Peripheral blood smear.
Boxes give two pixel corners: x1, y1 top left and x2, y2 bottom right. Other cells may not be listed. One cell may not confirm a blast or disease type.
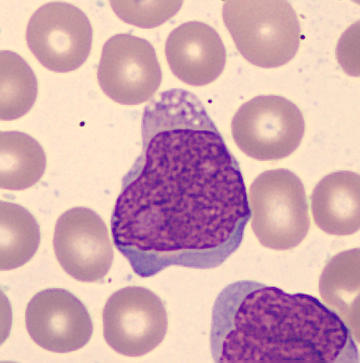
x1=107 y1=84 x2=251 y2=277: myeloblast